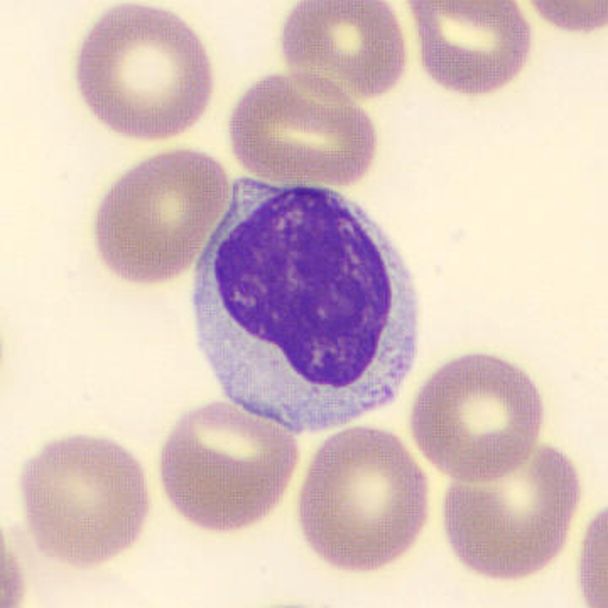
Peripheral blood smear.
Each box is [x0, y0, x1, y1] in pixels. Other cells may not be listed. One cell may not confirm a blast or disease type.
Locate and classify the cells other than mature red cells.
Large granular lymphocyte: [188, 176, 425, 437]